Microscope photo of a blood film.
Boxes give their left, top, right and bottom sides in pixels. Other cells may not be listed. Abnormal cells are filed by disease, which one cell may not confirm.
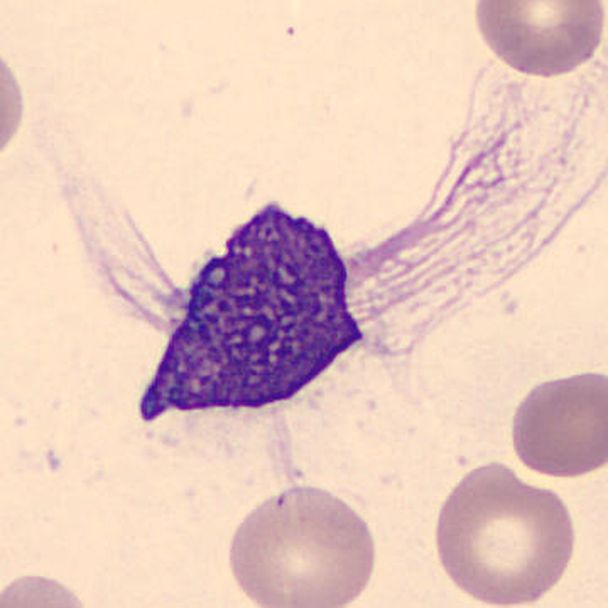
left=141, top=200, right=363, bottom=423: lysed cell